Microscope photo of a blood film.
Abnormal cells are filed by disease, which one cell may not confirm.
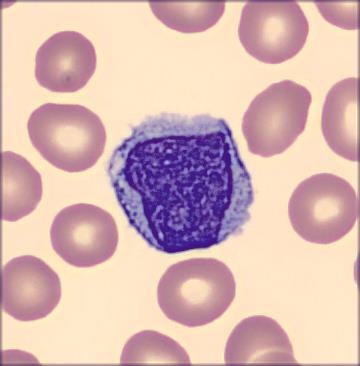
The cell is a marginal zone lymphoma cell.